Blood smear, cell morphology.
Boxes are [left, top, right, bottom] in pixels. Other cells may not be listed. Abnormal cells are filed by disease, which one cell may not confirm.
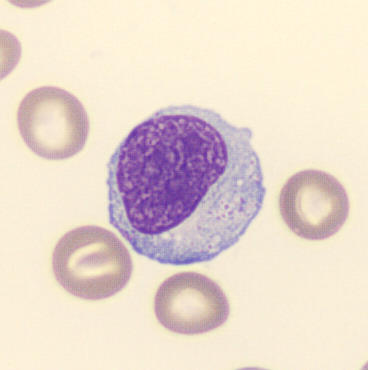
Hyperbasophilic/activated lymphocyte: [103, 102, 267, 268]